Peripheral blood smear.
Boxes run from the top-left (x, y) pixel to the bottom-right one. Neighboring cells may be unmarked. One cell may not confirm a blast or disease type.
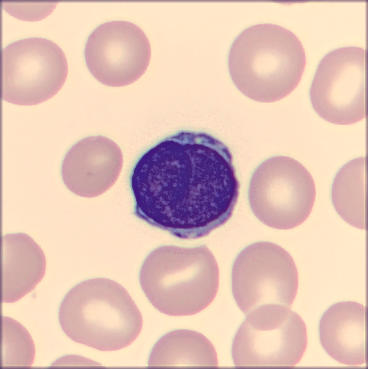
Sézary cell: (129, 126) to (239, 240)